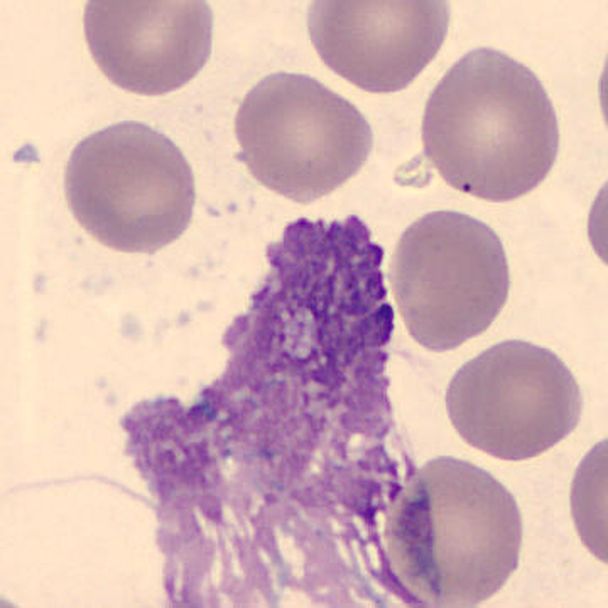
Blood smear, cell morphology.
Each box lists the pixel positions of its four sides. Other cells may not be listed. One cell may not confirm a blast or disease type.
left=137, top=213, right=418, bottom=606: lysed cell